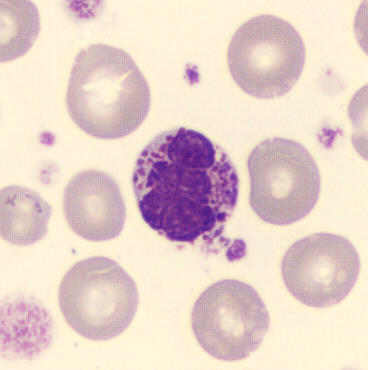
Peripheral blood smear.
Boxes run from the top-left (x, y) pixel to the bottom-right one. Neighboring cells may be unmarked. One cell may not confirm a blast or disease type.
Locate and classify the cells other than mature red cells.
Basophil: (130, 123) to (242, 253)